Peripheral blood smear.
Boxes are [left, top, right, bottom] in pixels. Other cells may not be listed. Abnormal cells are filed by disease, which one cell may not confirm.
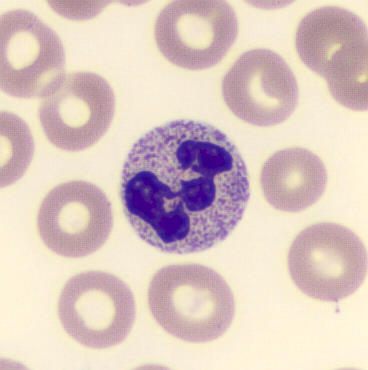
Neutrophil: [117, 117, 254, 259]